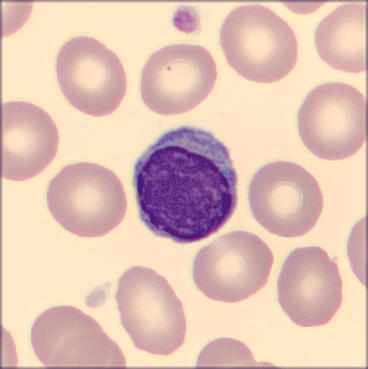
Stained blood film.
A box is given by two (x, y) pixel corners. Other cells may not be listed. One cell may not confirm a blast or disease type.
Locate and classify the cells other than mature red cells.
Lymphocyte: (131, 124)-(238, 244)